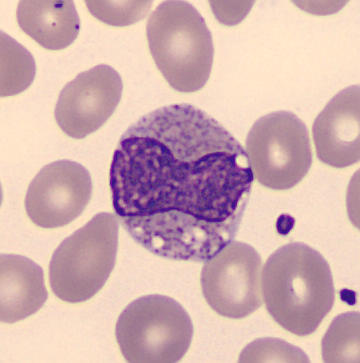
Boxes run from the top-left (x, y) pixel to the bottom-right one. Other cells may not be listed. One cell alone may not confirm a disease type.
Blood smear, cell morphology.
Metamyelocyte: (107, 103) to (254, 264)